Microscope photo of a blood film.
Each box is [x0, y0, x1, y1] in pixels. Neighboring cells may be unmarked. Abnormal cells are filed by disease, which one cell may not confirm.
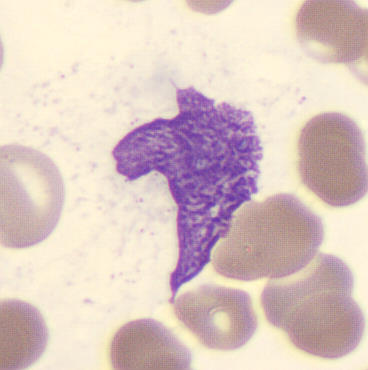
[112, 85, 264, 295]: lysed cell